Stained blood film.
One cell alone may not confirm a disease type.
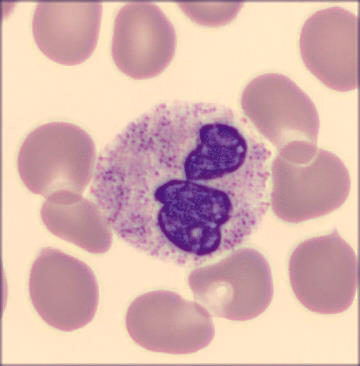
Neutrophil.